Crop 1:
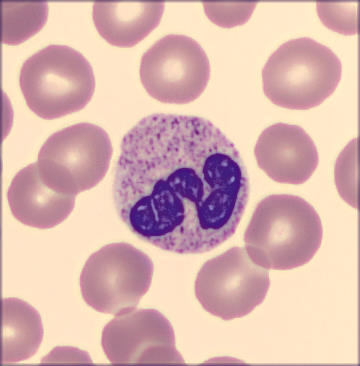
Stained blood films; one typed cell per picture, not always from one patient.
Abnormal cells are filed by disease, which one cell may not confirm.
Neutrophil.
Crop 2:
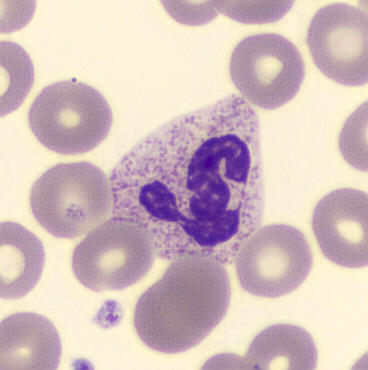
Neutrophil.
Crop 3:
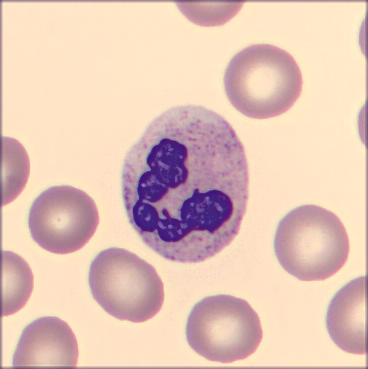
Neutrophil.
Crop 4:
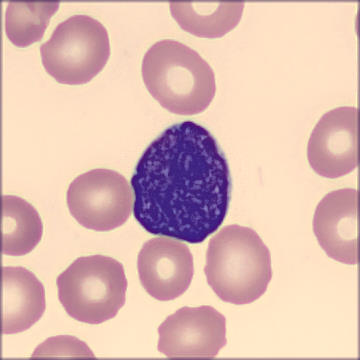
Undifferentiated blast.